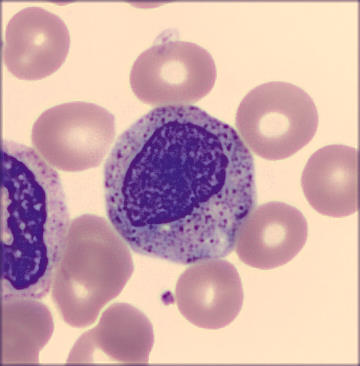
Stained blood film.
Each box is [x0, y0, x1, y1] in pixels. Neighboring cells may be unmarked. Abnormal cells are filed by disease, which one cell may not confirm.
Myelocyte: [100, 104, 255, 265]